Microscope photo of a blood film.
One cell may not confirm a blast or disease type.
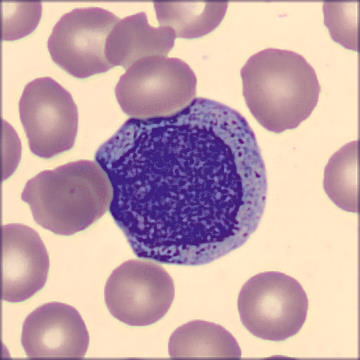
Classified as an acute promyelocytic leukemia (AML-M3) cell.